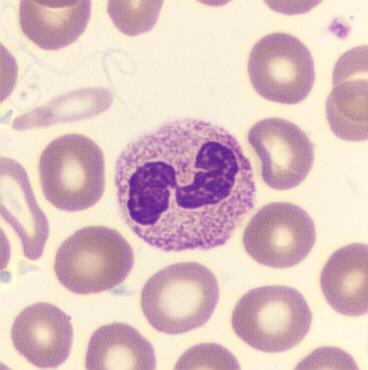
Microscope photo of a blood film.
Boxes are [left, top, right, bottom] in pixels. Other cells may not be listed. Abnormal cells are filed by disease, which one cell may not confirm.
[112, 116, 258, 257]: neutrophil